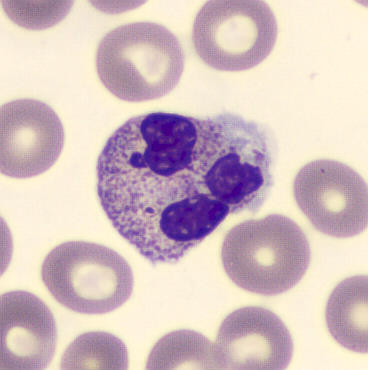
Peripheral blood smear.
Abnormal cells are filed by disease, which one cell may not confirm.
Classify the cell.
Neutrophil.